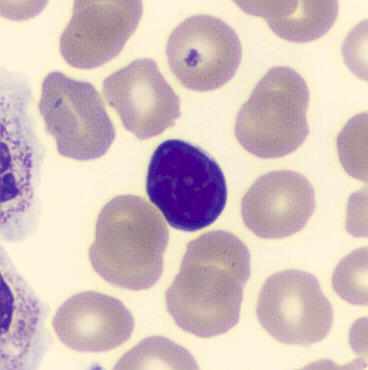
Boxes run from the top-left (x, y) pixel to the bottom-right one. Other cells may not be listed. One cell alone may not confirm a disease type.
Peripheral blood smear.
Chronic lymphocytic leukemia cell: (144, 135) to (230, 232)